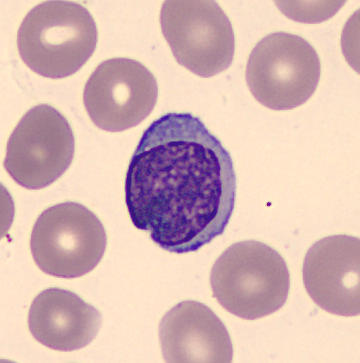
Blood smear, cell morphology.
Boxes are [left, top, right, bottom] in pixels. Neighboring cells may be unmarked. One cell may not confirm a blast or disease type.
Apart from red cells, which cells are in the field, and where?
Chronic lymphocytic leukemia cell: [123, 111, 237, 255]